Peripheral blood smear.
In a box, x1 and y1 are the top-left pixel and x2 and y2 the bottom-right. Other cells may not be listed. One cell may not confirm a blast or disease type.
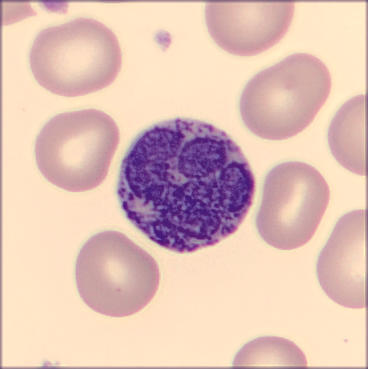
x1=115 y1=115 x2=256 y2=255: basophil